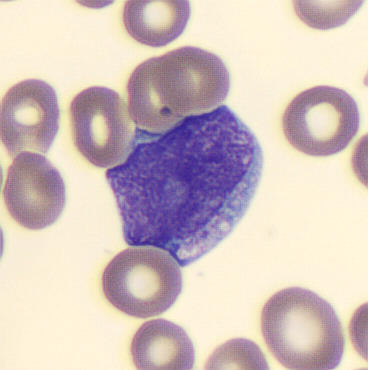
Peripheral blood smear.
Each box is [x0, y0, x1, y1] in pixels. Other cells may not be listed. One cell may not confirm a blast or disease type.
Myeloblast: [104, 101, 270, 270]